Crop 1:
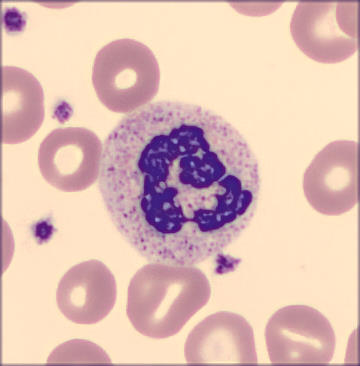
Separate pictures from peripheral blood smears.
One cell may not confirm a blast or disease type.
Neutrophil.
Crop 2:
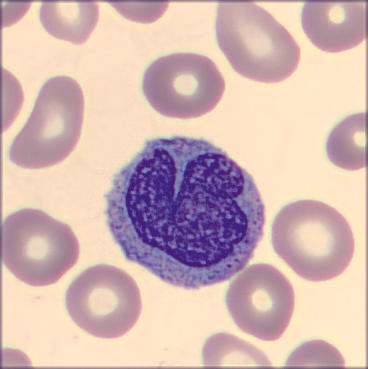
Monocyte.